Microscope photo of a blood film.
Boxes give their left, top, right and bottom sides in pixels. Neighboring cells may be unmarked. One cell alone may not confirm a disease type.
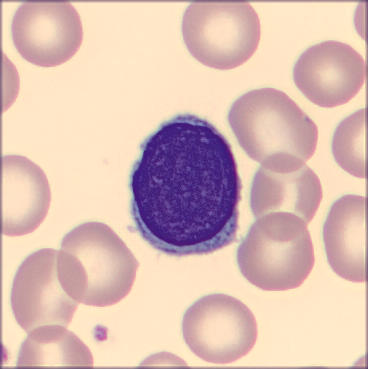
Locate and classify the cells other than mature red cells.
Sézary cell: left=127, top=112, right=242, bottom=258